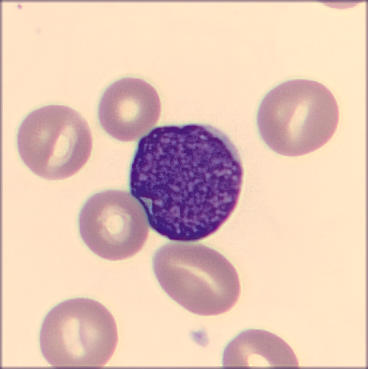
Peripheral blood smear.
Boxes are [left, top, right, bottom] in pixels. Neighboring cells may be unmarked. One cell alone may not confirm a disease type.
Lymphoblast: [128, 120, 243, 242]